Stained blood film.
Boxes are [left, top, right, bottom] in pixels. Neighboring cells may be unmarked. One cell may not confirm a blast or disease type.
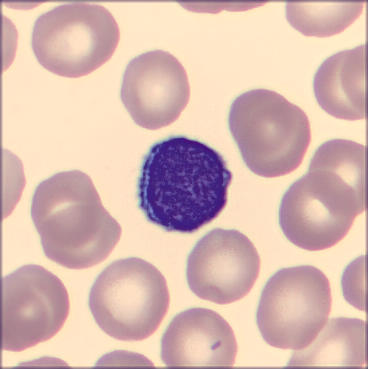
[134, 133, 231, 234]: lymphocyte